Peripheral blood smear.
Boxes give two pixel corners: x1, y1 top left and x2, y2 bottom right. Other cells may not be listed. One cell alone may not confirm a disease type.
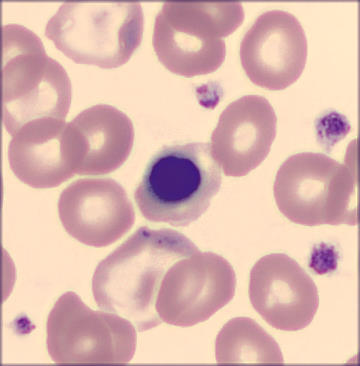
x1=132 y1=143 x2=221 y2=223: erythroblast